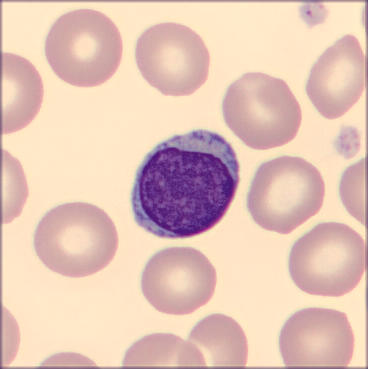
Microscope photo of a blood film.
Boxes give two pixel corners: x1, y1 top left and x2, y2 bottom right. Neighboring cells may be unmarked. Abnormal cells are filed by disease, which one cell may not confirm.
x1=130 y1=127 x2=240 y2=239: lymphocyte